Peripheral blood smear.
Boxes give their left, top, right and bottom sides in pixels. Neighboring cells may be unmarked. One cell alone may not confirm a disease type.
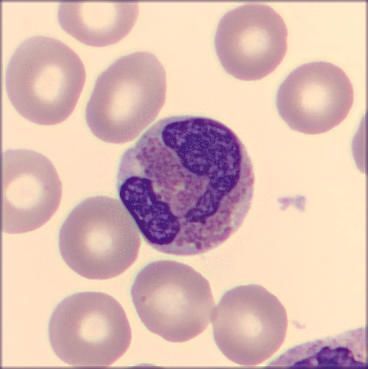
Eosinophil: left=115, top=114, right=256, bottom=259
Eosinophil: left=244, top=329, right=366, bottom=369